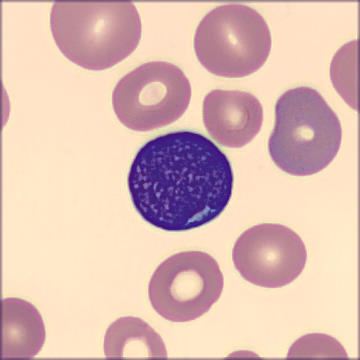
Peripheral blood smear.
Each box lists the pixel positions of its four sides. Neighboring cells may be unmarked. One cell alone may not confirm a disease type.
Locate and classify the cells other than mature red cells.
Lymphoblast: left=126, top=129, right=235, bottom=233